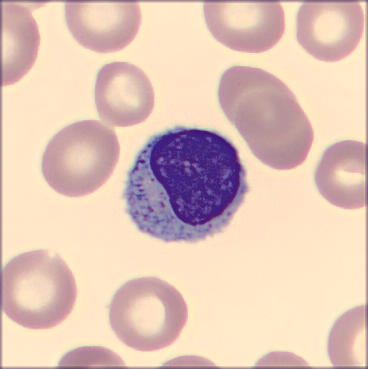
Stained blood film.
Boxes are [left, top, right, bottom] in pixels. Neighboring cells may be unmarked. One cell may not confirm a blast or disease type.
[121, 123, 248, 244]: large granular lymphocyte